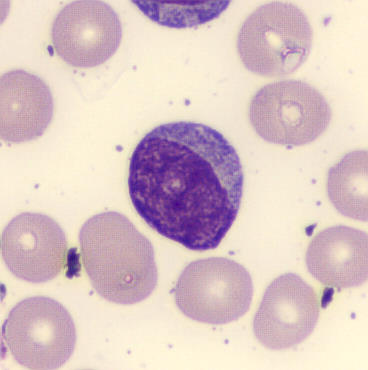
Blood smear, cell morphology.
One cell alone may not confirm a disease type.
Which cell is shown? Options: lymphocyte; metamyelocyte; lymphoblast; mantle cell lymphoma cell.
Lymphoblast.